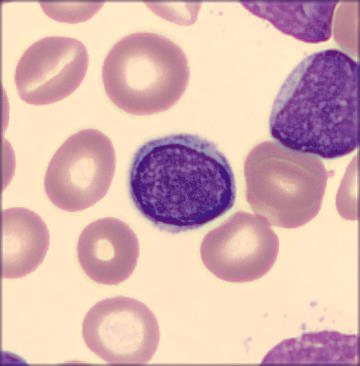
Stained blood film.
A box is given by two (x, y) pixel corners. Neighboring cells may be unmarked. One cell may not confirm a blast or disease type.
Chronic lymphocytic leukemia cell: (125, 131)-(237, 235)
Chronic lymphocytic leukemia cell: (267, 47)-(358, 161)